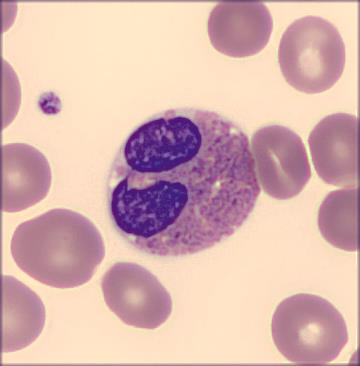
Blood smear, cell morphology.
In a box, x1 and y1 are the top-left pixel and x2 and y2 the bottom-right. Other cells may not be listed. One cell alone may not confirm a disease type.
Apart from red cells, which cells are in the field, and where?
Eosinophil: x1=105 y1=104 x2=260 y2=258